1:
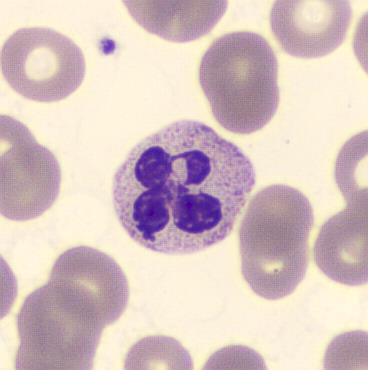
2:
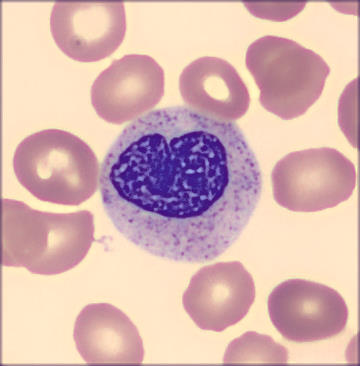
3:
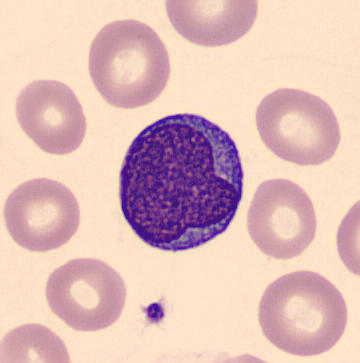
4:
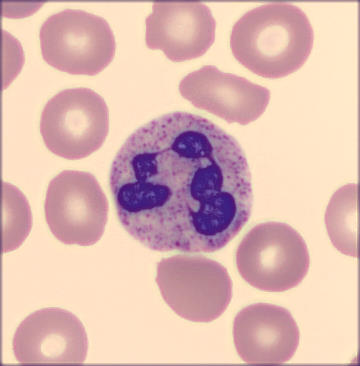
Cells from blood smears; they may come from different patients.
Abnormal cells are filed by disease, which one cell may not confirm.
1: neutrophil
2: metamyelocyte
3: marginal zone lymphoma cell
4: neutrophil